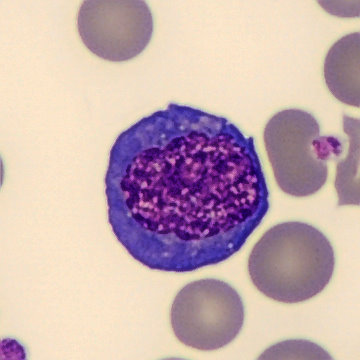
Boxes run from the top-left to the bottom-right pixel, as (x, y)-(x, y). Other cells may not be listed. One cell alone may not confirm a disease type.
Stained blood film.
(100, 98)-(273, 273): hyperbasophilic/activated lymphocyte